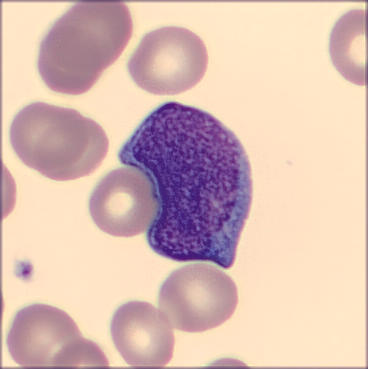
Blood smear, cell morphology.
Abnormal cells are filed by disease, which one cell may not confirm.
Undifferentiated blast.